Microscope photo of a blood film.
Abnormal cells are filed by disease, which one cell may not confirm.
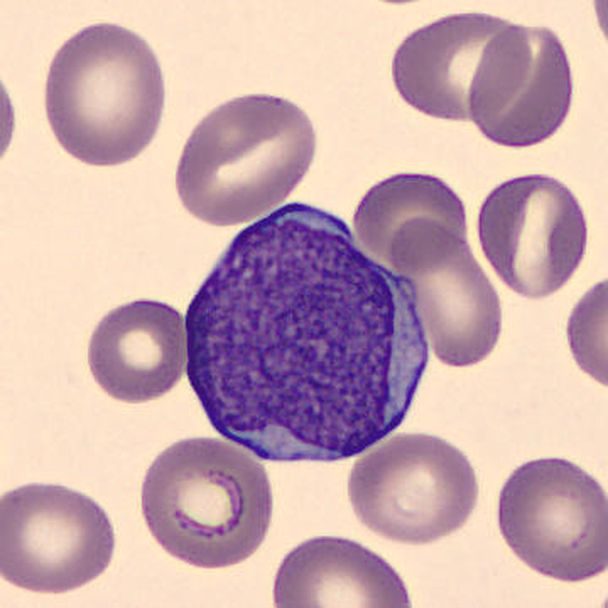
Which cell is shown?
Myeloblast.